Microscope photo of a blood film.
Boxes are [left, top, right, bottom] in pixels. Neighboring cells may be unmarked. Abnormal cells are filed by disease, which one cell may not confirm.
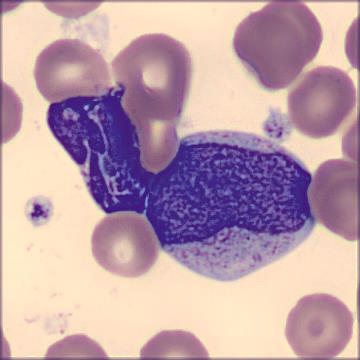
Acute promyelocytic leukemia (AML-M3) cell: [142, 128, 318, 283]